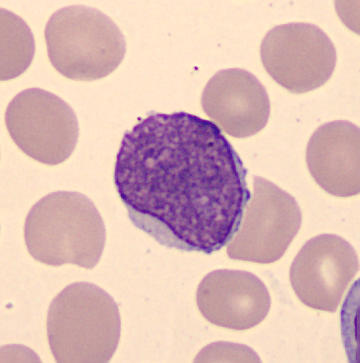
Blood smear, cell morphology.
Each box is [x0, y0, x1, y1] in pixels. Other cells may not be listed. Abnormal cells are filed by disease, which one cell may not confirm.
[111, 108, 252, 256]: mantle cell lymphoma cell